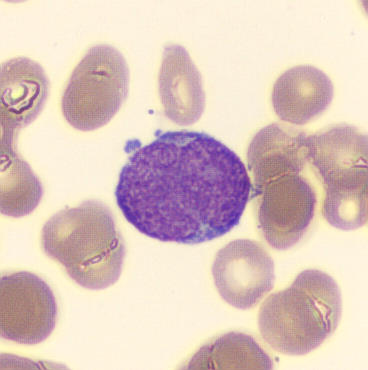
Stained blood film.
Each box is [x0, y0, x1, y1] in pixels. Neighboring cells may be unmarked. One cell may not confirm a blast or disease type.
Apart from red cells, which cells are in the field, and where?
Acute promyelocytic leukemia (AML-M3) cell: [110, 125, 253, 250]